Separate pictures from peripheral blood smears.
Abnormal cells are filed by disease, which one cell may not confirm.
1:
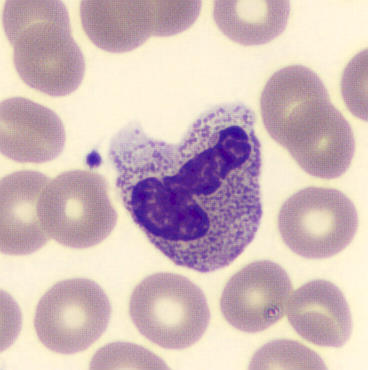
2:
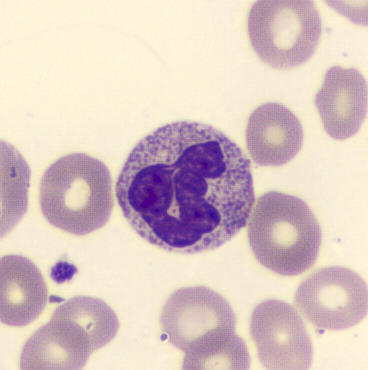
1: neutrophil
2: neutrophil